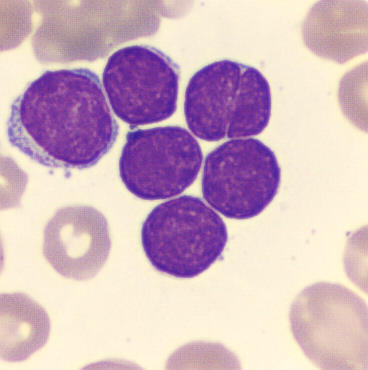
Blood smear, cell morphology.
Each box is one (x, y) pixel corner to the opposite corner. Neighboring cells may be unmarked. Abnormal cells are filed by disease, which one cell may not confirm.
5 cells are marked: follicular lymphoma cell (5).
(5, 66) to (117, 171): follicular lymphoma cell
(101, 44) to (181, 127): follicular lymphoma cell
(116, 123) to (203, 201): follicular lymphoma cell
(181, 56) to (274, 142): follicular lymphoma cell
(200, 136) to (283, 220): follicular lymphoma cell